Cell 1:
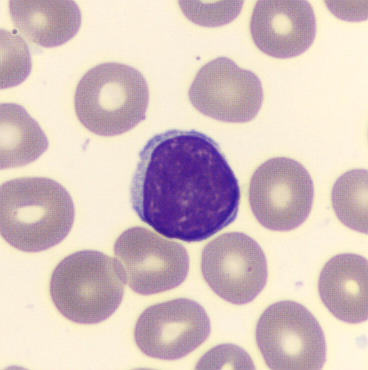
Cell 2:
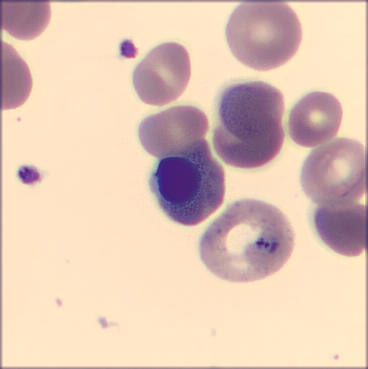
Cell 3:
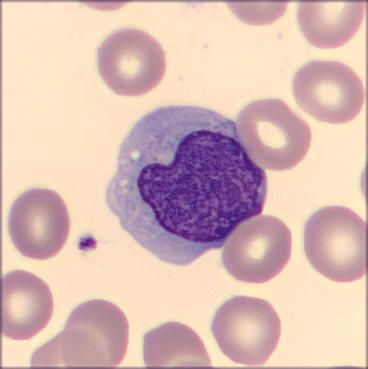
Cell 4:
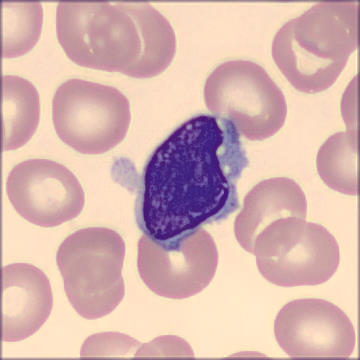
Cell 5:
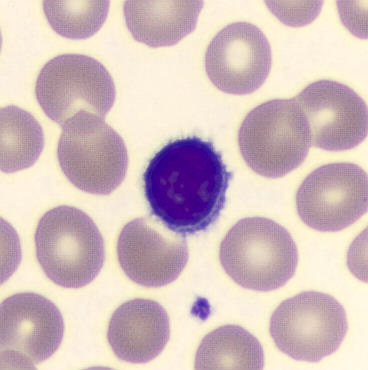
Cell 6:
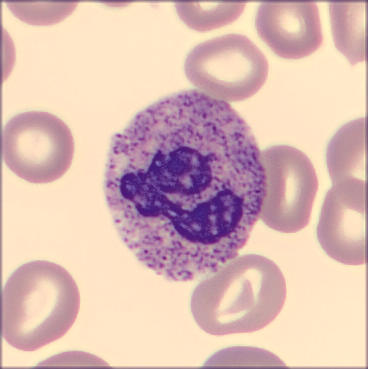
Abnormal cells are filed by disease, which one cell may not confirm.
Stained blood films; one typed cell per picture, not always from one patient.
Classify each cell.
Cell 1: chronic lymphocytic leukemia cell
Cell 2: erythroblast
Cell 3: hyperbasophilic/activated lymphocyte
Cell 4: large granular lymphocyte
Cell 5: lymphocyte
Cell 6: neutrophil